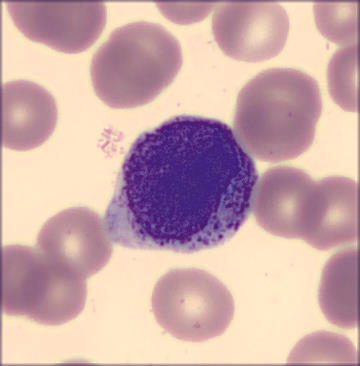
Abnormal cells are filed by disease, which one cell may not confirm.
Stained blood film.
Classified as an acute promyelocytic leukemia (AML-M3) cell.